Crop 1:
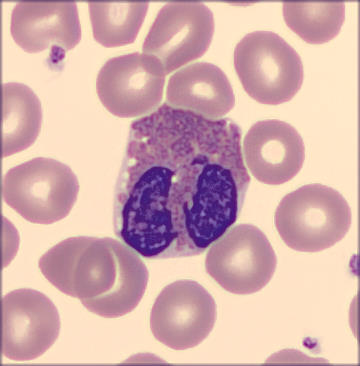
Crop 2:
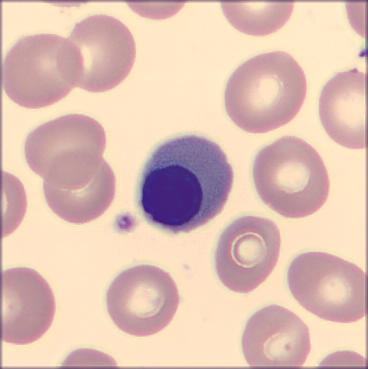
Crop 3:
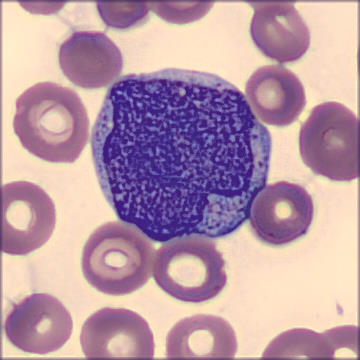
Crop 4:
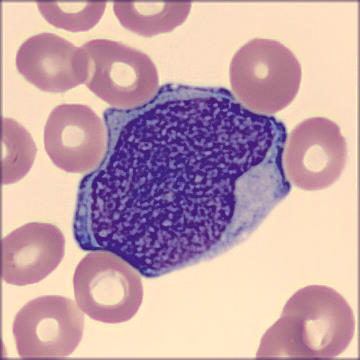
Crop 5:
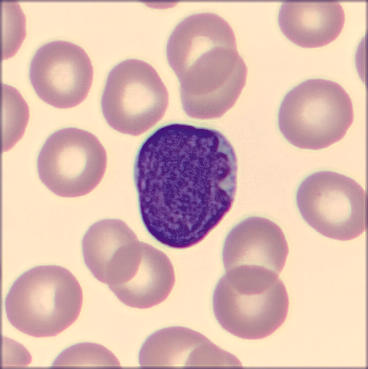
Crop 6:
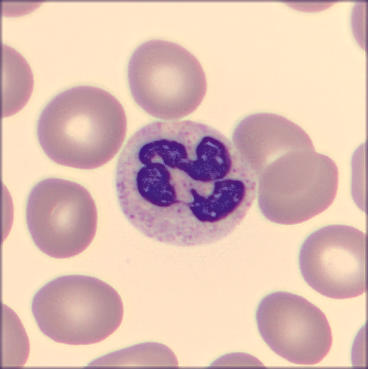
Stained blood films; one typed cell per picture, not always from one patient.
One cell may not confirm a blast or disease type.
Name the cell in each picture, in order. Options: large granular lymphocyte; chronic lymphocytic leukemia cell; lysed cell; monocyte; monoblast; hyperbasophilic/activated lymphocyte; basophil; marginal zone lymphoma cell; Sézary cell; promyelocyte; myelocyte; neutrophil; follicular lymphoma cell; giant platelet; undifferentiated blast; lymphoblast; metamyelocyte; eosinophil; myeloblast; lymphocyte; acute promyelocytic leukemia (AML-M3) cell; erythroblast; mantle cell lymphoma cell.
Crop 1: eosinophil
Crop 2: erythroblast
Crop 3: acute promyelocytic leukemia (AML-M3) cell
Crop 4: undifferentiated blast
Crop 5: lymphoblast
Crop 6: neutrophil